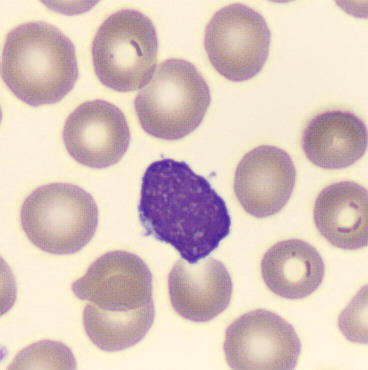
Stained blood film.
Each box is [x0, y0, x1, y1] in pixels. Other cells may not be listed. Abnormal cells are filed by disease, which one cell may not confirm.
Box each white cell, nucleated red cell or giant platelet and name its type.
Lymphoblast: [134, 154, 232, 263]